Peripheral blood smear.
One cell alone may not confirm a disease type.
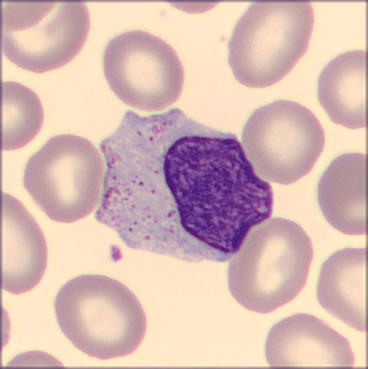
Classified as a large granular lymphocyte.